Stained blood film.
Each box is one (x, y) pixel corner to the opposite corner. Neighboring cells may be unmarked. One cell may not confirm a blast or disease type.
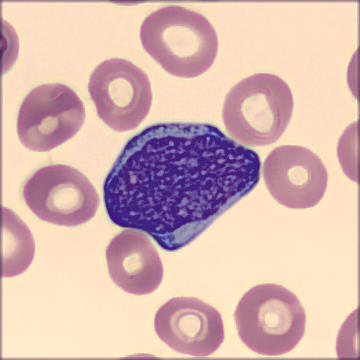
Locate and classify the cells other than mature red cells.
Undifferentiated blast: (101, 118) to (261, 252)